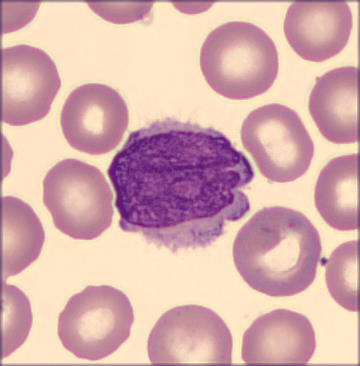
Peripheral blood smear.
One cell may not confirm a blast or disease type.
Mantle cell lymphoma cell.